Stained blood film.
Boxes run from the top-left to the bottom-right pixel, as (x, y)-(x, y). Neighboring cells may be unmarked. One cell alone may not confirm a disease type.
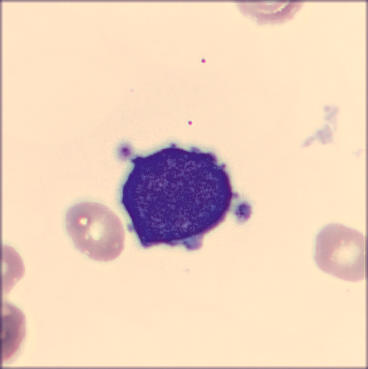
Lymphocyte: (118, 139)-(234, 251)